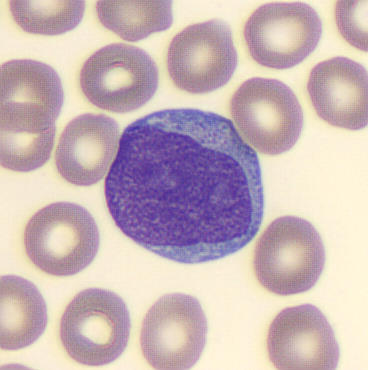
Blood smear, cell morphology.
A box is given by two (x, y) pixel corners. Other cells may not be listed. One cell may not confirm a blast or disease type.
Myeloblast: (102, 105)-(269, 267)